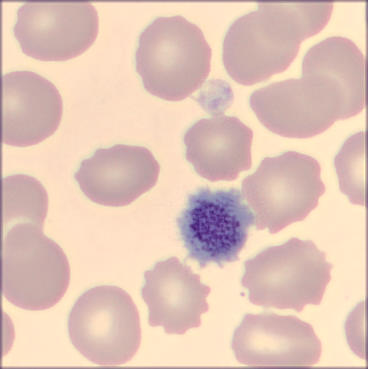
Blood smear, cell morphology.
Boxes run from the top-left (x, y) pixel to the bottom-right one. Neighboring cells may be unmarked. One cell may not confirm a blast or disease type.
(173, 186) to (251, 266): giant platelet